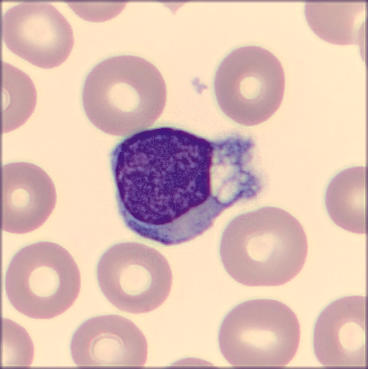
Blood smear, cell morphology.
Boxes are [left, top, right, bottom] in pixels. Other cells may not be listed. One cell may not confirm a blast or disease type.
Chronic lymphocytic leukemia cell: [107, 124, 260, 247]